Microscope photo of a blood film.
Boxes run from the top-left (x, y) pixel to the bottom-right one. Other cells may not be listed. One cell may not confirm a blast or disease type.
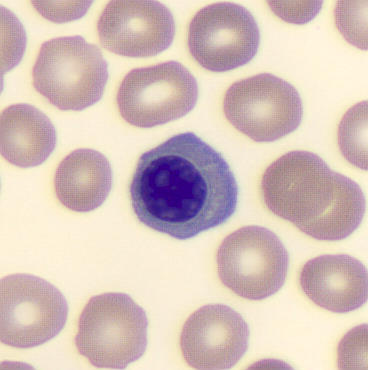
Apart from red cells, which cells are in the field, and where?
Erythroblast: (128, 130) to (240, 241)